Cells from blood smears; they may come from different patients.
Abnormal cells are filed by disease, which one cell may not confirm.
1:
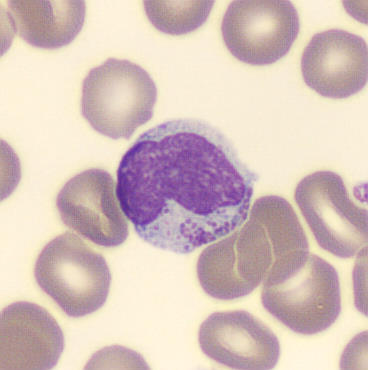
Large granular lymphocyte.
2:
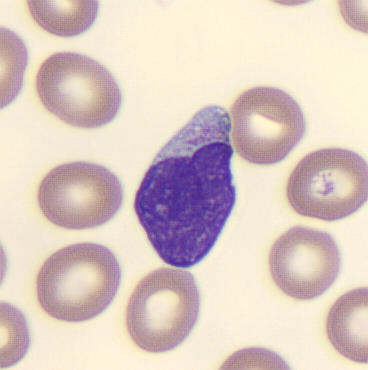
Myeloblast.